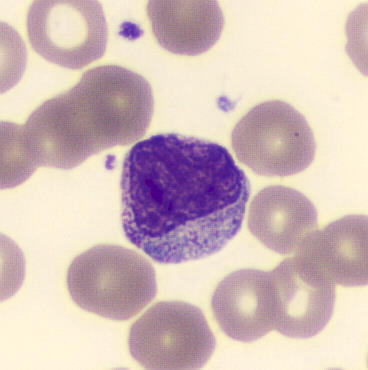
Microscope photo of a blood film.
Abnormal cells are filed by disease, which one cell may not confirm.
Myelocyte.